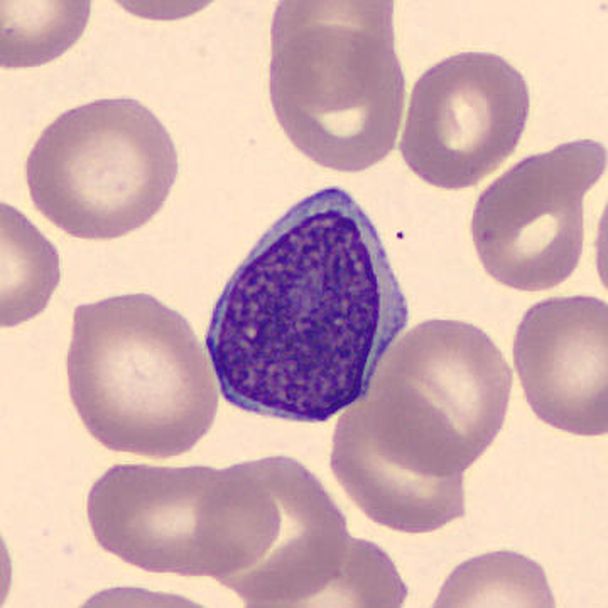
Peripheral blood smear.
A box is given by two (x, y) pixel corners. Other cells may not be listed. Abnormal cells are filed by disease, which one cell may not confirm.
(205, 187)-(409, 425): undifferentiated blast